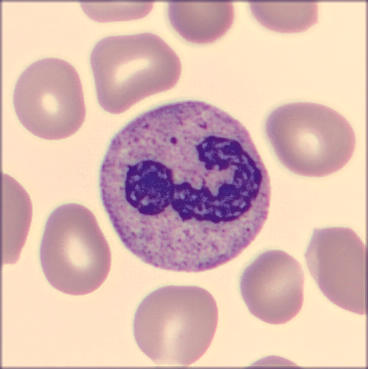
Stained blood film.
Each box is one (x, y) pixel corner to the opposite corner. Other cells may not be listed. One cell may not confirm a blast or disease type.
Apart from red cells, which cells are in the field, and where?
Neutrophil: (96, 98) to (273, 275)